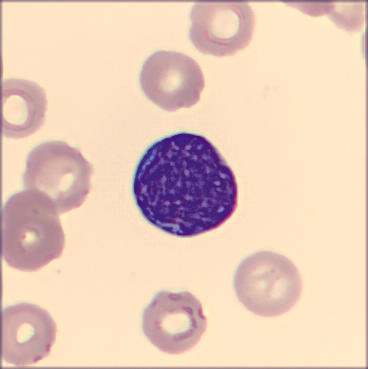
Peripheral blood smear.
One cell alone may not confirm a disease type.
This is a lymphoblast.